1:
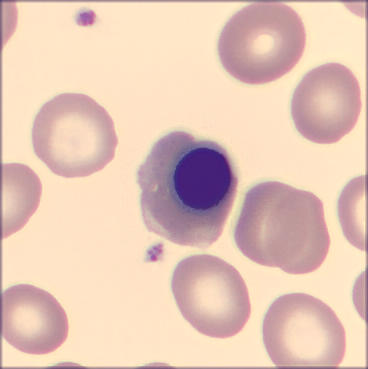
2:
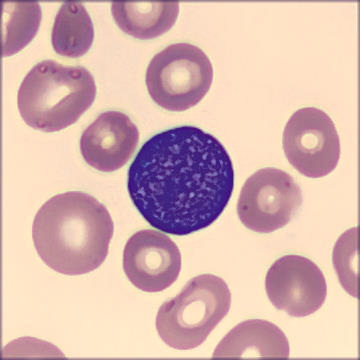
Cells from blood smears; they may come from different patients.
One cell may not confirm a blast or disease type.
1: erythroblast
2: lymphoblast